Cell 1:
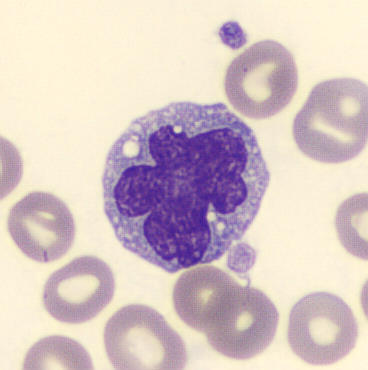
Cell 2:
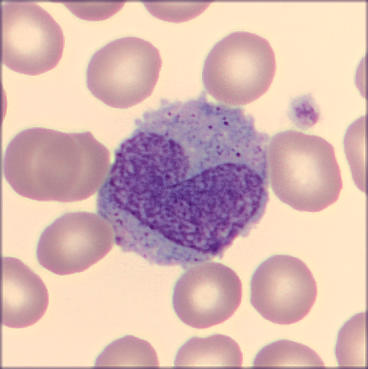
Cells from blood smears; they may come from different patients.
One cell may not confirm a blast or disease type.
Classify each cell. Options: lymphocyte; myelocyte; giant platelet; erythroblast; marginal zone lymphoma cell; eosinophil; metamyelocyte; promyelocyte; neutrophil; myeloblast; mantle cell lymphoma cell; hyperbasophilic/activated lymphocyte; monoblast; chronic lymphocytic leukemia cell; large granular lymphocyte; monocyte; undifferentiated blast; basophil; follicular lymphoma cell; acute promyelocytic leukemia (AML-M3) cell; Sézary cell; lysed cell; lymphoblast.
Cell 1: monocyte
Cell 2: monocyte